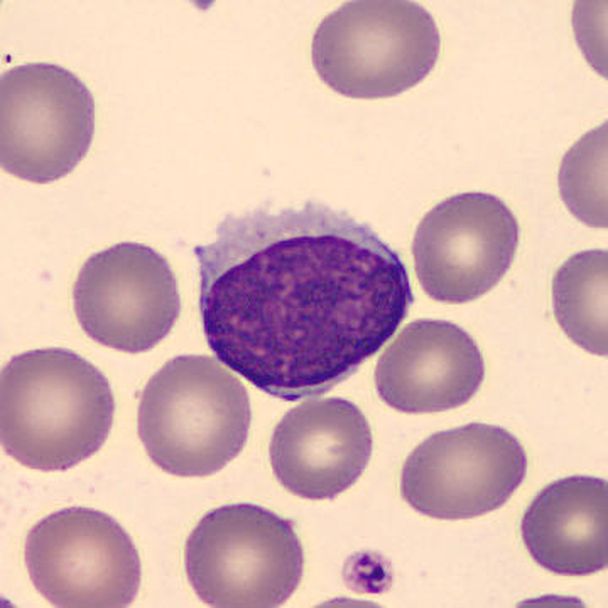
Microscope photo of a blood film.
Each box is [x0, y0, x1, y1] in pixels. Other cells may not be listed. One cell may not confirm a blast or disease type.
[196, 197, 414, 400]: marginal zone lymphoma cell